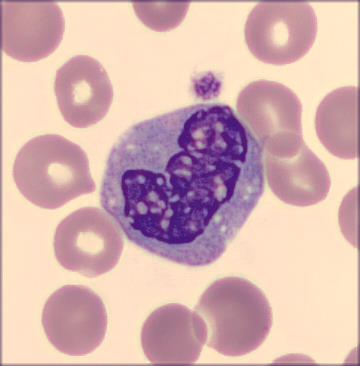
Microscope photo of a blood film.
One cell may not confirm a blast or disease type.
This is a monocyte.